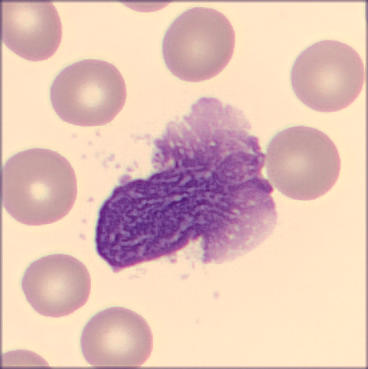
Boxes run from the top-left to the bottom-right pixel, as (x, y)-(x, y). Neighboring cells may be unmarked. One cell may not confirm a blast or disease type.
Microscope photo of a blood film.
Lysed cell: (92, 101)-(272, 274)